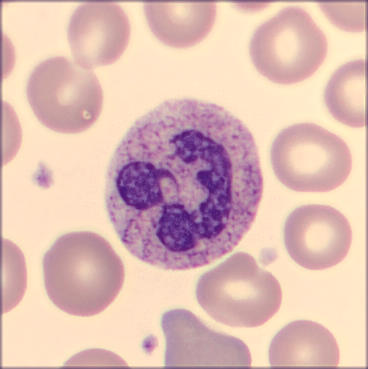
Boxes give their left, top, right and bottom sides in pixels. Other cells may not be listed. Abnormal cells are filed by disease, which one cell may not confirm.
Blood smear, cell morphology.
Neutrophil: left=103, top=98, right=264, bottom=272